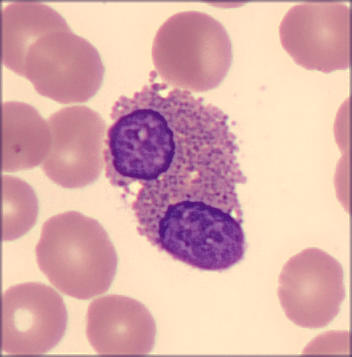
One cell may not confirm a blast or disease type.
Microscope photo of a blood film.
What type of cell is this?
Eosinophil.